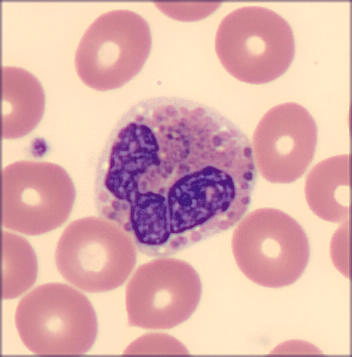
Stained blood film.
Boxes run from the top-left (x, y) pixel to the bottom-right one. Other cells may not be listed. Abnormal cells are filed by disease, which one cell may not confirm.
Eosinophil: (93, 95) to (256, 255)